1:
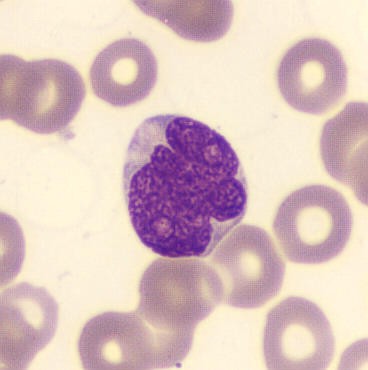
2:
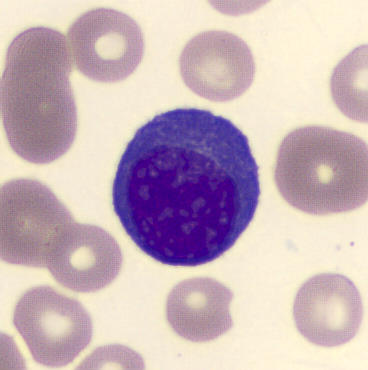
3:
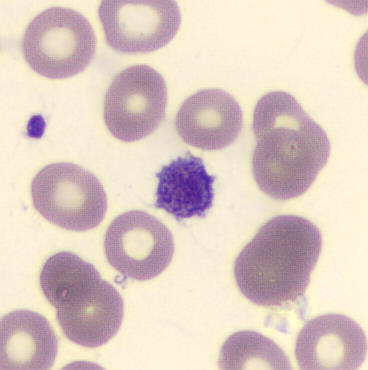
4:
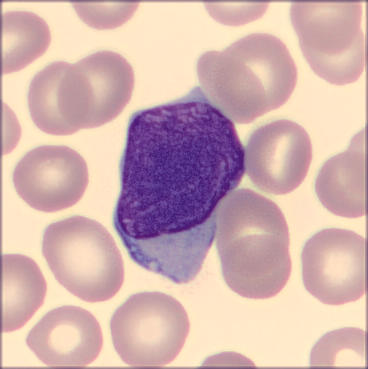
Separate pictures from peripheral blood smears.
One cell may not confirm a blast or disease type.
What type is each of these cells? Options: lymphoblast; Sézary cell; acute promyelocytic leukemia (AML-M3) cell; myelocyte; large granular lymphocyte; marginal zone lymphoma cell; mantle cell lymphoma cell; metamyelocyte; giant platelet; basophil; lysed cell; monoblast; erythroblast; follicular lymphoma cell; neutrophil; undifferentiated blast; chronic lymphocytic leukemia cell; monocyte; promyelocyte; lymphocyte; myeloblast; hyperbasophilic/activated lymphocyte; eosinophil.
1: myeloblast
2: hyperbasophilic/activated lymphocyte
3: giant platelet
4: Sézary cell